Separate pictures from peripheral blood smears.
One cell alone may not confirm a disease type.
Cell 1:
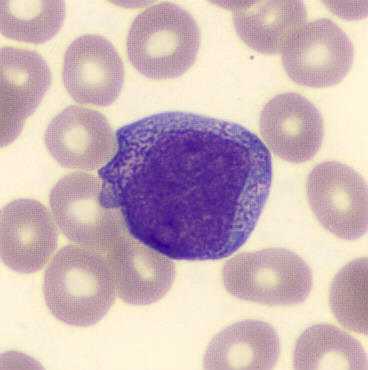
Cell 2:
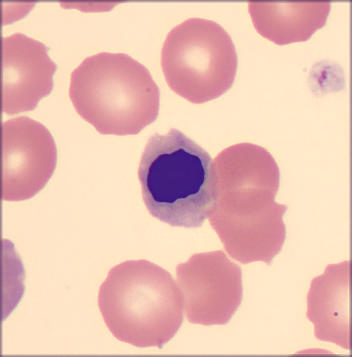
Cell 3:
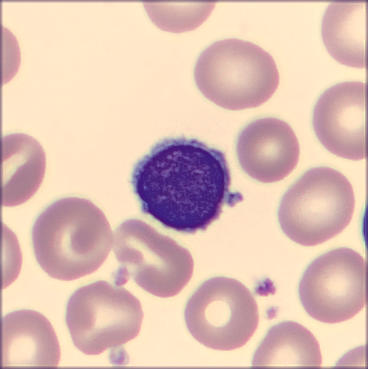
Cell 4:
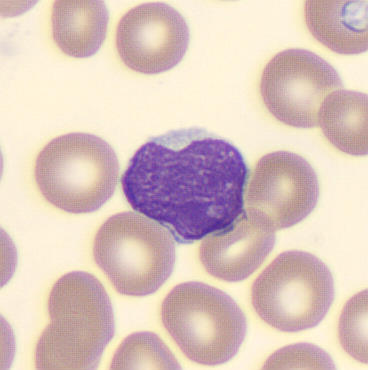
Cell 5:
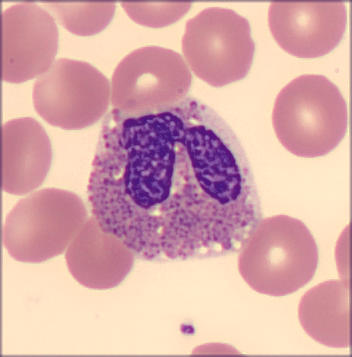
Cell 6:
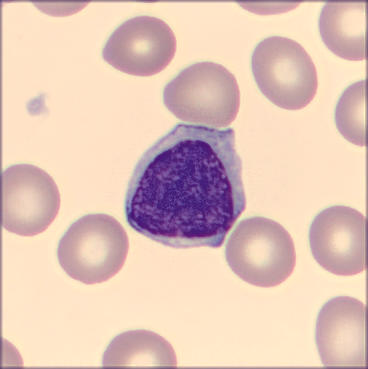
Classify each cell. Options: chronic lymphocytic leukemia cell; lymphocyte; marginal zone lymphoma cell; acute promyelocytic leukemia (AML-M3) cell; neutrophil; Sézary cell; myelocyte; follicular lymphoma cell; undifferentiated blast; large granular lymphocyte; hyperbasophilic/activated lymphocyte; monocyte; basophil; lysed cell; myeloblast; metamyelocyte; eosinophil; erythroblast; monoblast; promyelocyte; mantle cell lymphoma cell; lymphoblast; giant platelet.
Cell 1: promyelocyte
Cell 2: erythroblast
Cell 3: lymphocyte
Cell 4: lymphoblast
Cell 5: eosinophil
Cell 6: chronic lymphocytic leukemia cell